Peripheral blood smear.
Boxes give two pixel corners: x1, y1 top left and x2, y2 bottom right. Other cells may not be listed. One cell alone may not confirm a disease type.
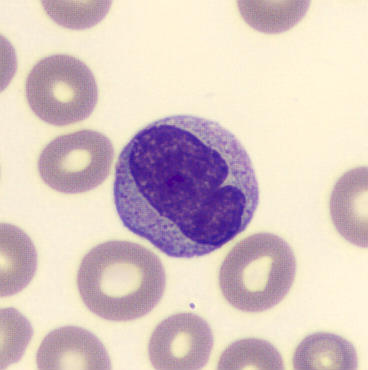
x1=110 y1=111 x2=262 y2=261: metamyelocyte